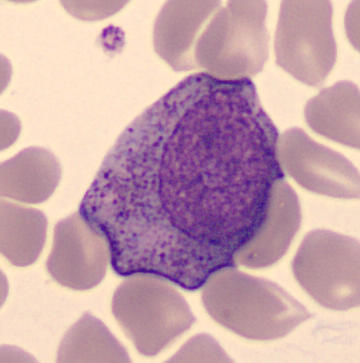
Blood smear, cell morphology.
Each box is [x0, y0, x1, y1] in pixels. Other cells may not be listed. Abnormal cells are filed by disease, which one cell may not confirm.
[81, 69, 290, 291]: promyelocyte